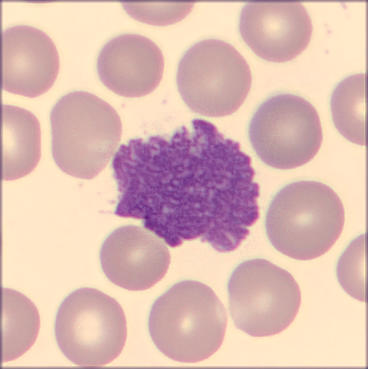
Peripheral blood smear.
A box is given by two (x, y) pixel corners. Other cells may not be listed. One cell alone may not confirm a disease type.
Lysed cell: (110, 117)-(261, 253)